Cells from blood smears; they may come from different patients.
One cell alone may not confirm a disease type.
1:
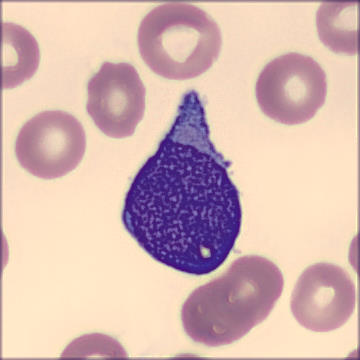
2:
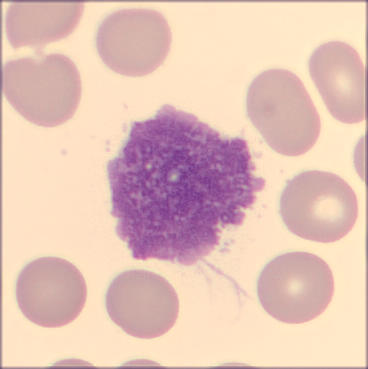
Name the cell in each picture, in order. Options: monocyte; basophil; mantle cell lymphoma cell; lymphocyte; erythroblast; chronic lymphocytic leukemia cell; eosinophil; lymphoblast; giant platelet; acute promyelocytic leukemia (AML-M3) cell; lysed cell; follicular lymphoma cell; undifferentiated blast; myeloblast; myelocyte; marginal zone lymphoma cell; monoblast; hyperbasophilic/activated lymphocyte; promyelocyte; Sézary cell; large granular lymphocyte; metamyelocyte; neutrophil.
1: undifferentiated blast
2: lysed cell